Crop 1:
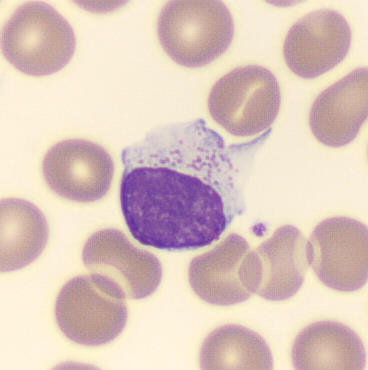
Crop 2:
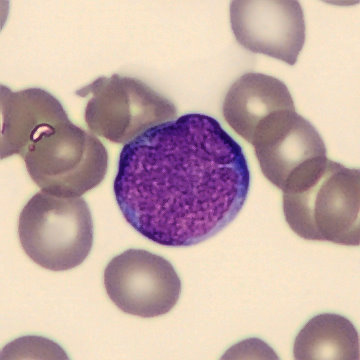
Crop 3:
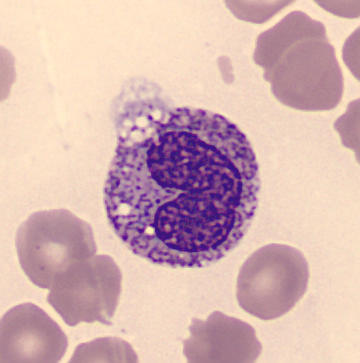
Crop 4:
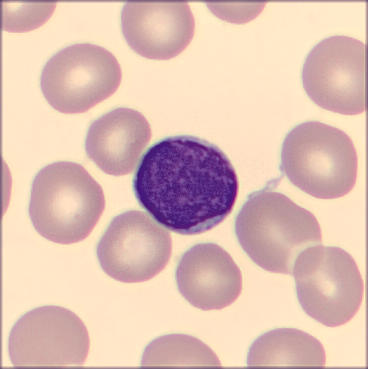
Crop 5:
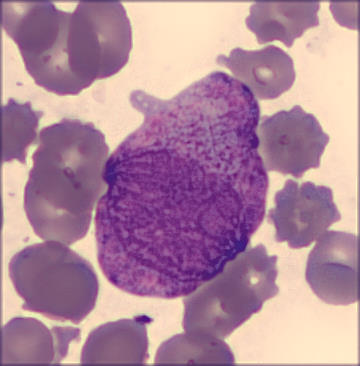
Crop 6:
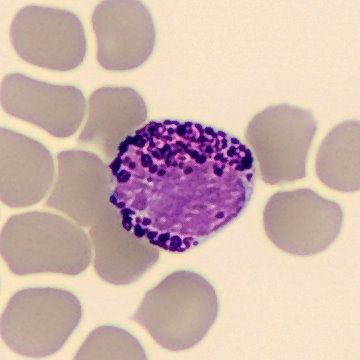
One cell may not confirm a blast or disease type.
Stained blood films; one typed cell per picture, not always from one patient.
Crop 1: large granular lymphocyte
Crop 2: undifferentiated blast
Crop 3: metamyelocyte
Crop 4: chronic lymphocytic leukemia cell
Crop 5: acute promyelocytic leukemia (AML-M3) cell
Crop 6: basophil